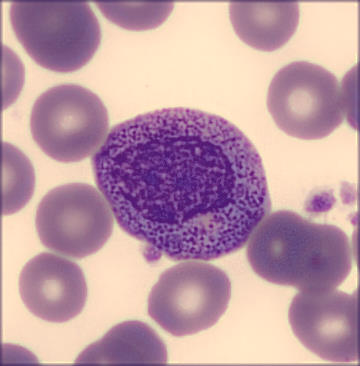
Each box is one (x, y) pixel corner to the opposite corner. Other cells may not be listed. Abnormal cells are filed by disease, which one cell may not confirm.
Microscope photo of a blood film.
Promyelocyte: (90, 105) to (271, 262)